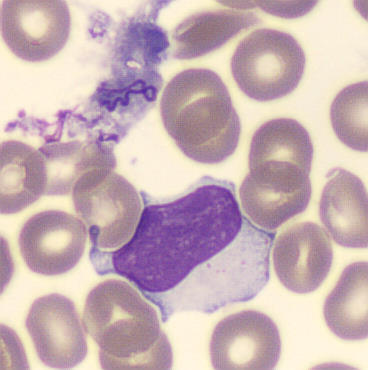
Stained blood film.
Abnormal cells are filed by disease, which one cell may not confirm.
The cell is a large granular lymphocyte.